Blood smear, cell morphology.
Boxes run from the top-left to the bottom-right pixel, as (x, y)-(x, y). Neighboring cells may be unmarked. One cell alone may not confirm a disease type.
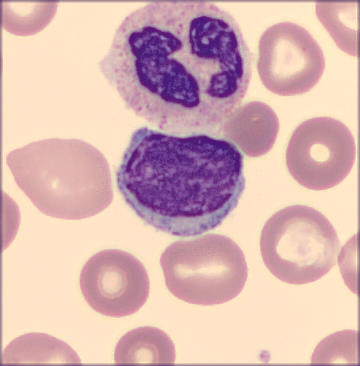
(115, 122)-(246, 238): chronic lymphocytic leukemia cell